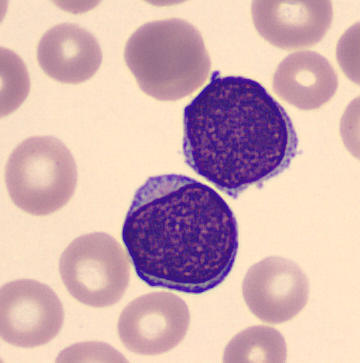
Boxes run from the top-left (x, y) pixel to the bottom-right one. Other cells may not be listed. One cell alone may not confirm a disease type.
Microscope photo of a blood film.
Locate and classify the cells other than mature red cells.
Lymphocyte: (121, 171) to (240, 293)
Lymphocyte: (180, 70) to (298, 197)